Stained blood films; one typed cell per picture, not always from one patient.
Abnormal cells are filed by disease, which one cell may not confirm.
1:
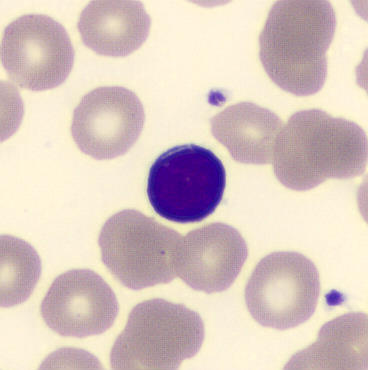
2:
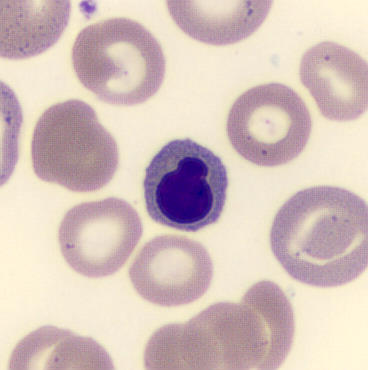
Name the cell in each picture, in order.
1: chronic lymphocytic leukemia cell
2: erythroblast